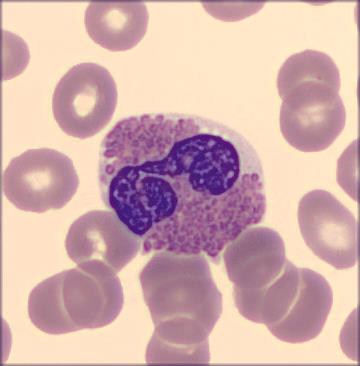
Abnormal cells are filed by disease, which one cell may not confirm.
Peripheral blood smear.
Classified as an eosinophil.